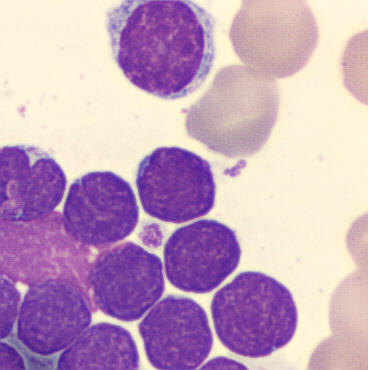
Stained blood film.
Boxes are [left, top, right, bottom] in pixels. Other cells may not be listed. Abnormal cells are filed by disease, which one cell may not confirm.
9 cells are marked: follicular lymphoma cell (8) and lysed cell (1).
Lysed cell: [0, 214, 98, 272]
Follicular lymphoma cell: [20, 279, 76, 351]
Follicular lymphoma cell: [54, 151, 141, 233]
Follicular lymphoma cell: [90, 240, 165, 322]
Follicular lymphoma cell: [106, 0, 218, 100]
Follicular lymphoma cell: [129, 311, 204, 366]
Follicular lymphoma cell: [132, 145, 216, 222]
Follicular lymphoma cell: [162, 217, 243, 295]
Follicular lymphoma cell: [209, 269, 300, 357]